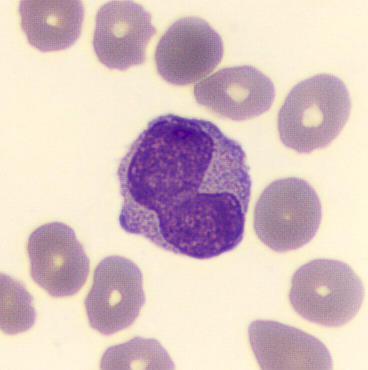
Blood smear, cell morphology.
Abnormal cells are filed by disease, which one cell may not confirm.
Classified as an acute promyelocytic leukemia (AML-M3) cell.